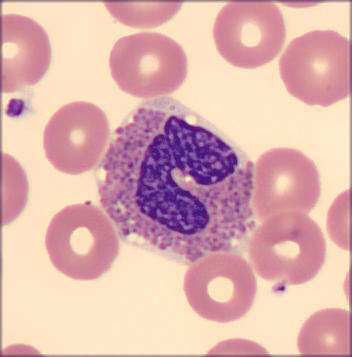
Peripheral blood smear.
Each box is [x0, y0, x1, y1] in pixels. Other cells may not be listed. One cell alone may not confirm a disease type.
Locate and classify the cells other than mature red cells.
Eosinophil: [96, 95, 255, 266]